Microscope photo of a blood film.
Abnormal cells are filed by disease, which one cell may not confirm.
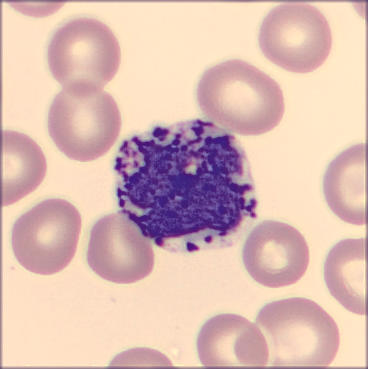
Classified as a basophil.